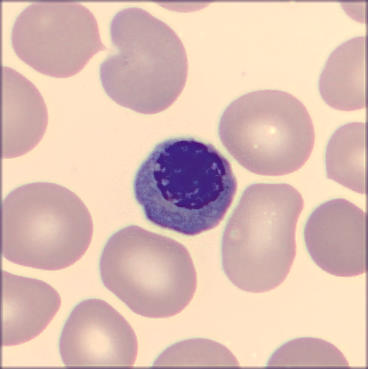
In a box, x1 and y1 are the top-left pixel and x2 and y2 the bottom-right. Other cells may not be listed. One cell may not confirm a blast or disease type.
Peripheral blood smear.
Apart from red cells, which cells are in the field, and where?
Erythroblast: x1=132 y1=134 x2=236 y2=236